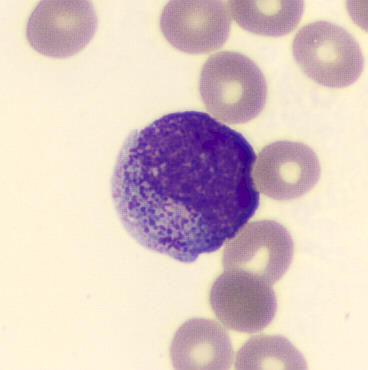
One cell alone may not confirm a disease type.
Peripheral blood smear.
Promyelocyte.